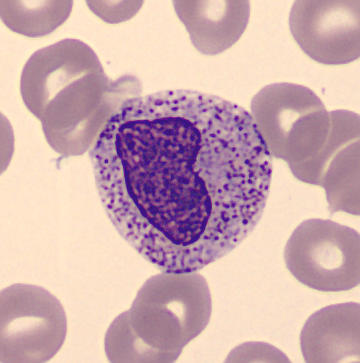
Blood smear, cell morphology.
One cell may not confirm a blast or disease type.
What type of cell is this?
The cell is a metamyelocyte.